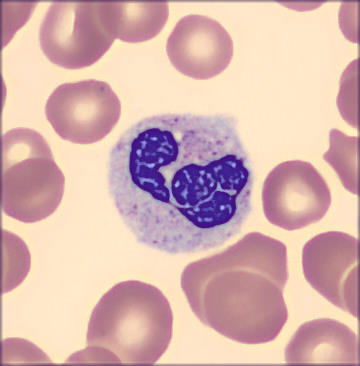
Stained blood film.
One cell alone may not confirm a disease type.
Neutrophil.